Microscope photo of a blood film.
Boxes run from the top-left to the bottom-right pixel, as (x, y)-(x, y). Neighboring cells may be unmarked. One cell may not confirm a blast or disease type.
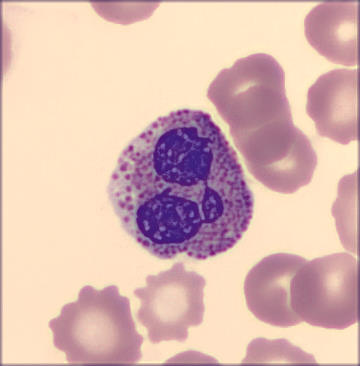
Eosinophil: (106, 107)-(254, 261)